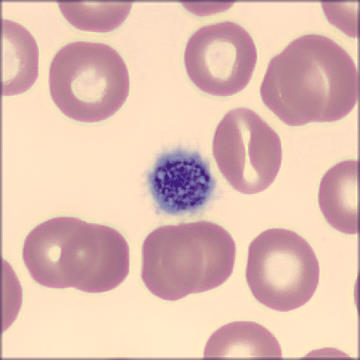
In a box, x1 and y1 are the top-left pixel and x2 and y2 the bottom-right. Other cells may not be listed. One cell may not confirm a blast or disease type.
Blood smear, cell morphology.
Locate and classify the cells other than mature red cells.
Giant platelet: x1=144 y1=141 x2=206 y2=214